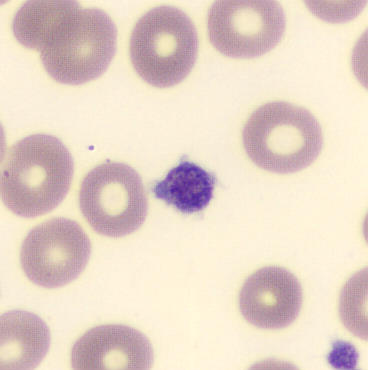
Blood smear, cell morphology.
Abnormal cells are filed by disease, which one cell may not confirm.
Cell type: giant platelet.